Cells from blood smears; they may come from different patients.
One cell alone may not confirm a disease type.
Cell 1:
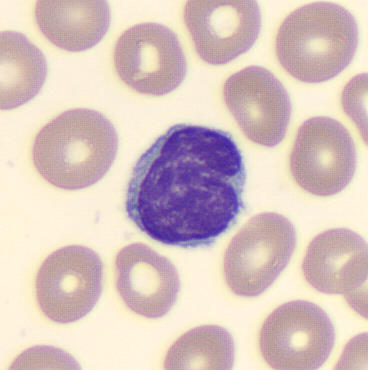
Chronic lymphocytic leukemia cell.
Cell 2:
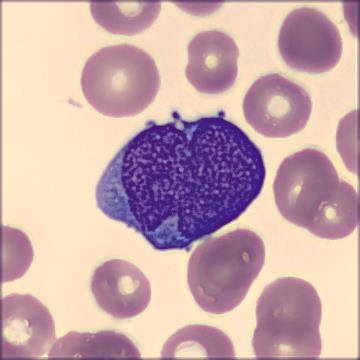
Undifferentiated blast.
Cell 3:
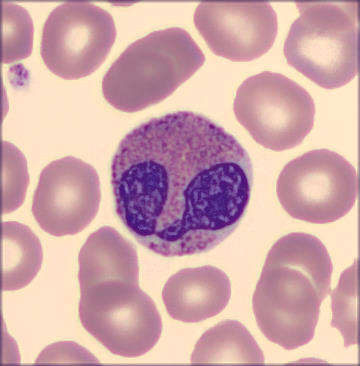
Eosinophil.
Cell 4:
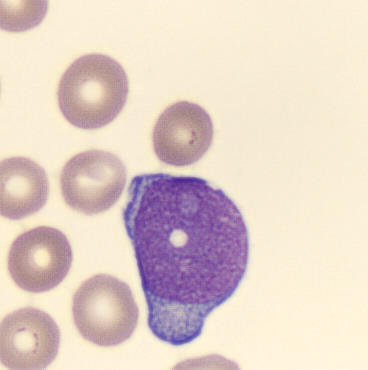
Undifferentiated blast.
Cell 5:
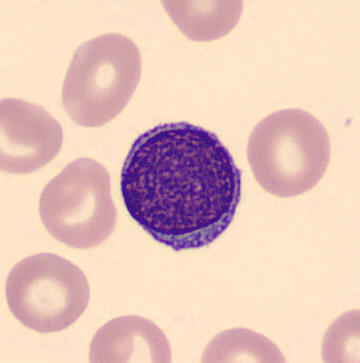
Marginal zone lymphoma cell.
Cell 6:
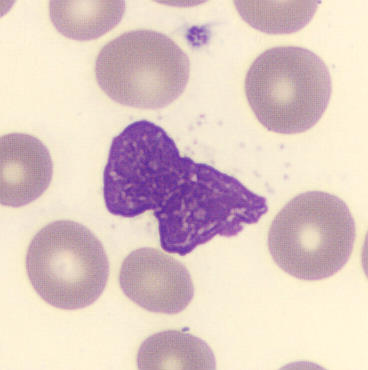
Lysed cell.